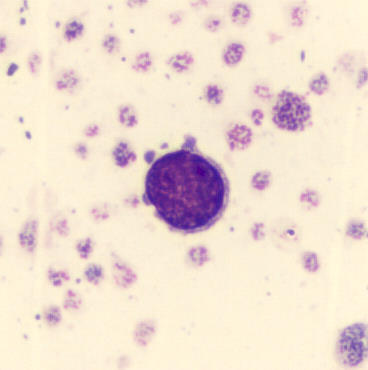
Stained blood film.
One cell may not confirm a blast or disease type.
This is a Sézary cell.